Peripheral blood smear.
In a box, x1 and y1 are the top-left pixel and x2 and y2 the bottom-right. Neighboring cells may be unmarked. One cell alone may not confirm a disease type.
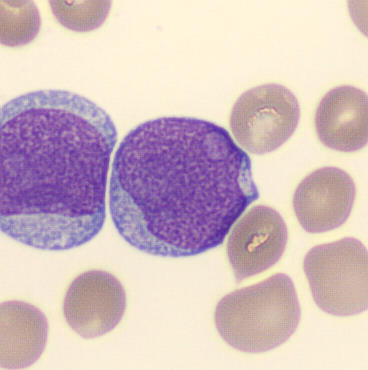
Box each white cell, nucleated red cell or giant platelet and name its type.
Monoblast: x1=7 y1=80 x2=106 y2=261
Monoblast: x1=106 y1=114 x2=258 y2=261